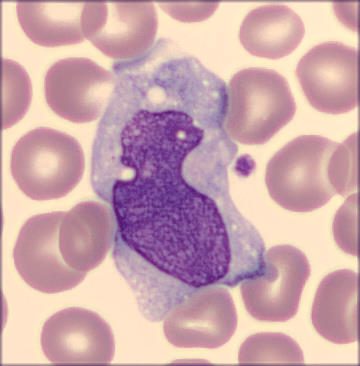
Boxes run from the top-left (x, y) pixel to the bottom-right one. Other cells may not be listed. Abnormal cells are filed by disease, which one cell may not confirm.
Blood smear, cell morphology.
Monocyte: (89, 46) to (261, 325)